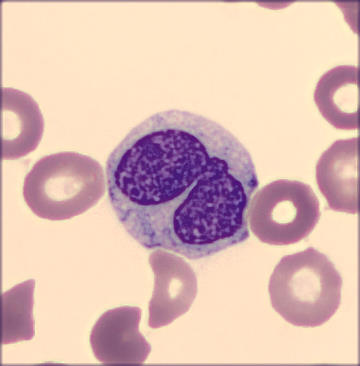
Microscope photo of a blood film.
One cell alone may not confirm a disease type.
Monocyte.